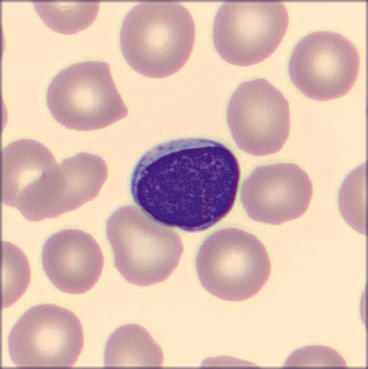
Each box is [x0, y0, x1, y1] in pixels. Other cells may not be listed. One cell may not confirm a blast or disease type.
Peripheral blood smear.
Chronic lymphocytic leukemia cell: [128, 134, 241, 231]